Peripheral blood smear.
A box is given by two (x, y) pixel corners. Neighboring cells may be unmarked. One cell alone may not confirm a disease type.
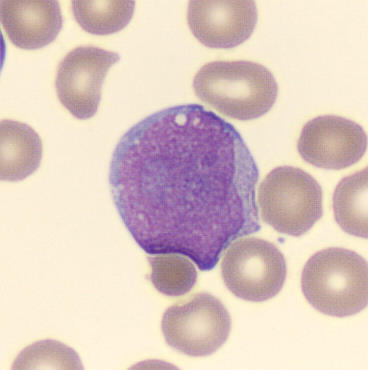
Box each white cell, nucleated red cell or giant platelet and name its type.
Undifferentiated blast: (104, 99)-(262, 291)